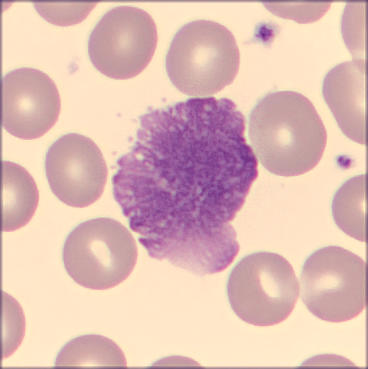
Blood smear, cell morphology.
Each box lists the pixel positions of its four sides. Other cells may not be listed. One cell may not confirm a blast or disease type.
Lysed cell: left=110, top=98, right=257, bottom=276